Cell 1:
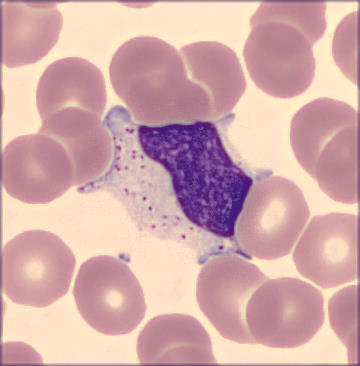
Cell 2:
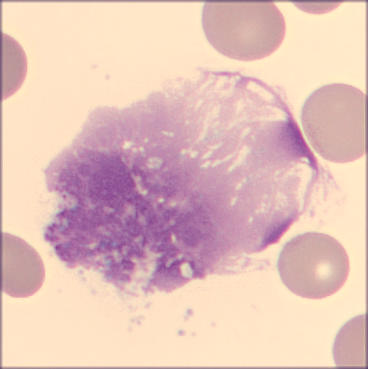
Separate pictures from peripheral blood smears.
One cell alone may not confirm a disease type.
Cell 1: large granular lymphocyte
Cell 2: lysed cell